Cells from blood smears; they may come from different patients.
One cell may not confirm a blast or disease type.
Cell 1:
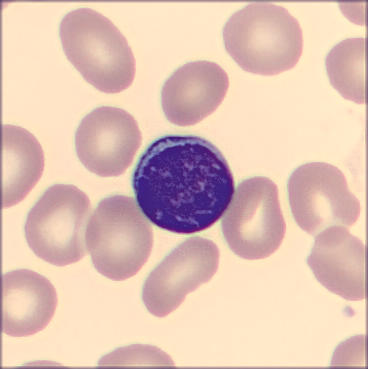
Chronic lymphocytic leukemia cell.
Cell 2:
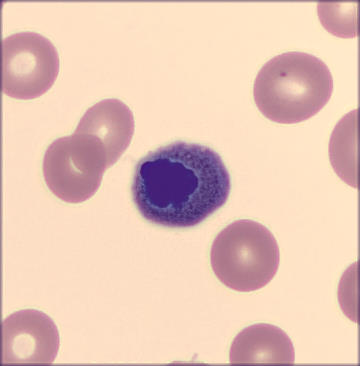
Erythroblast.
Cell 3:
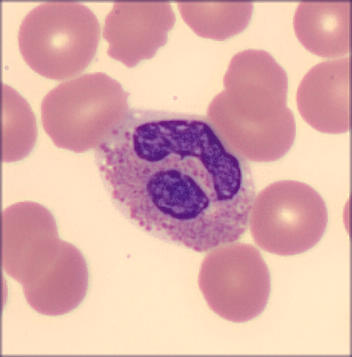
Eosinophil.
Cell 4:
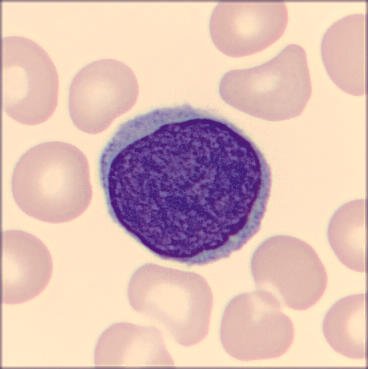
Sézary cell.